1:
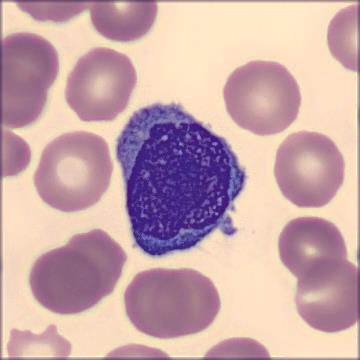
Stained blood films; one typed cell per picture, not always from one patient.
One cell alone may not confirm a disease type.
Acute promyelocytic leukemia (AML-M3) cell.
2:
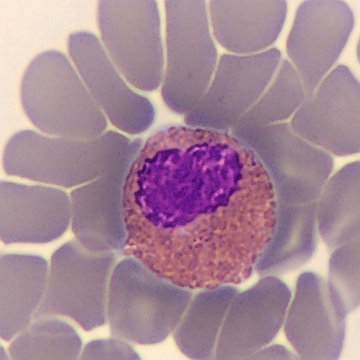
Eosinophil.